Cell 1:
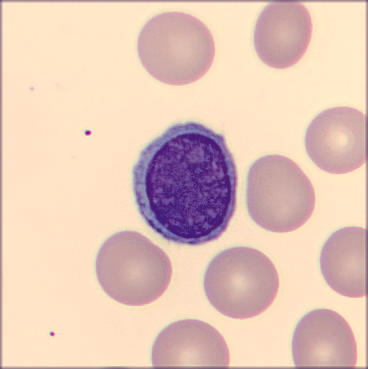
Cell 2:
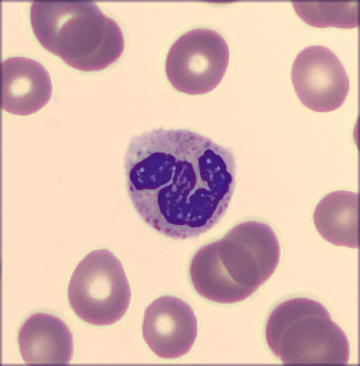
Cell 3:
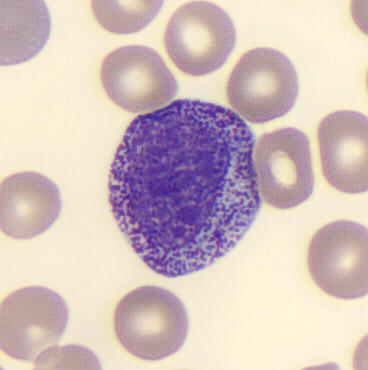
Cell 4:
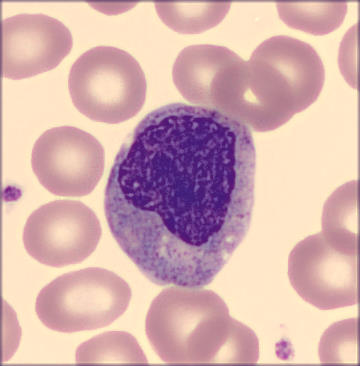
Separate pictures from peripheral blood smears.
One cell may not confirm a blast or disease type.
Cell 1: follicular lymphoma cell
Cell 2: neutrophil
Cell 3: promyelocyte
Cell 4: myelocyte